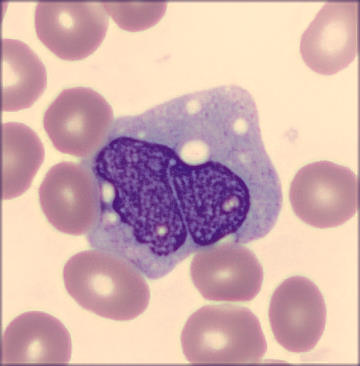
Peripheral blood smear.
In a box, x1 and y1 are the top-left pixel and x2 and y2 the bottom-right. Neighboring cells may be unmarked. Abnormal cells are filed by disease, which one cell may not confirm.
Monocyte: x1=82 y1=86 x2=283 y2=279